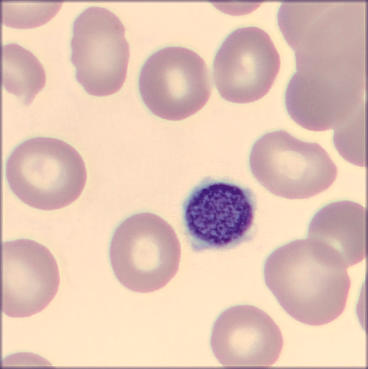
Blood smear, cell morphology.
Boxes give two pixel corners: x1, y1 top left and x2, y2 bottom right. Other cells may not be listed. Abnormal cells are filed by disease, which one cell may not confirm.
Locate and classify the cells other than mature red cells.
Giant platelet: x1=179 y1=178 x2=258 y2=251